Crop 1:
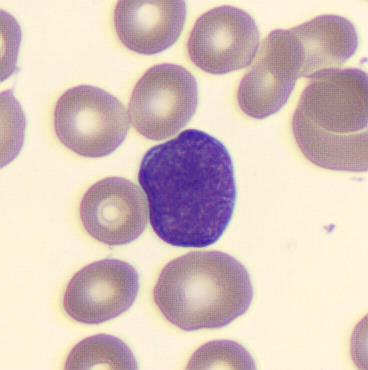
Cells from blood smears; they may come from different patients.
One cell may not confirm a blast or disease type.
Lymphoblast.
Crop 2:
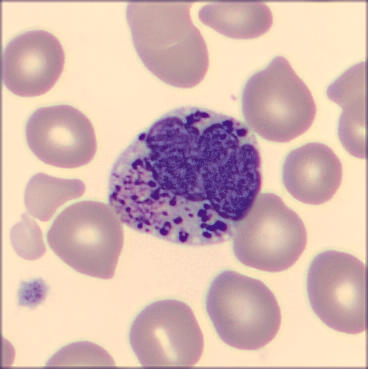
Basophil.